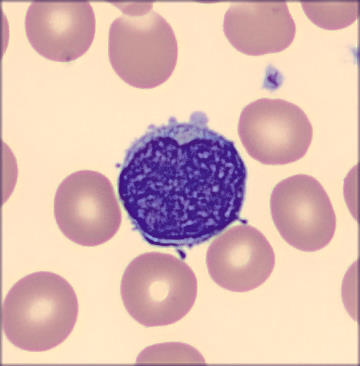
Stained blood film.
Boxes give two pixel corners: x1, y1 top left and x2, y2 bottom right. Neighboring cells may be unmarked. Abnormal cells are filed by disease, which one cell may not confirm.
Marginal zone lymphoma cell: x1=115 y1=111 x2=249 y2=249